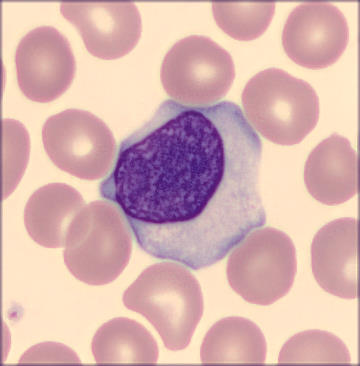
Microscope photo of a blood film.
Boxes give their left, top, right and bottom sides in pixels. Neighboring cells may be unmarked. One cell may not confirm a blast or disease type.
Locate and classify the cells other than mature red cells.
Hyperbasophilic/activated lymphocyte: left=99, top=98, right=266, bottom=271